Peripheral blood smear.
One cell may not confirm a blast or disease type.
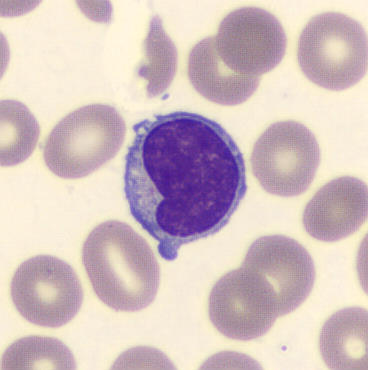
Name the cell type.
Lymphocyte.